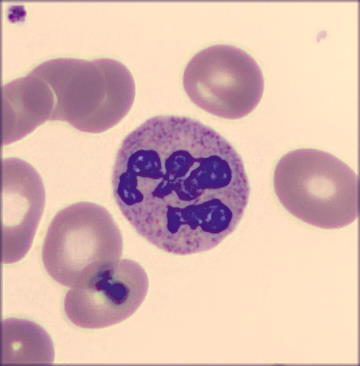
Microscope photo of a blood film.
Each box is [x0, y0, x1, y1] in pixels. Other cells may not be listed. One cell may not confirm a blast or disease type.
[109, 114, 250, 258]: neutrophil